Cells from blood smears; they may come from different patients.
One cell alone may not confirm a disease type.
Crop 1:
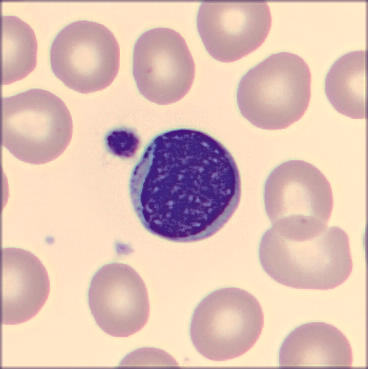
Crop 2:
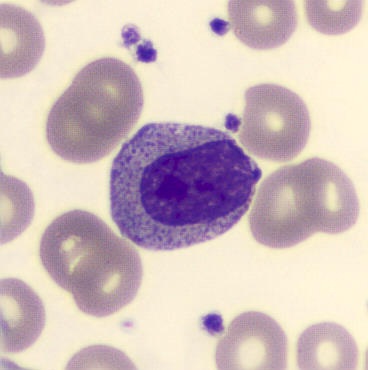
Crop 1: chronic lymphocytic leukemia cell
Crop 2: myelocyte